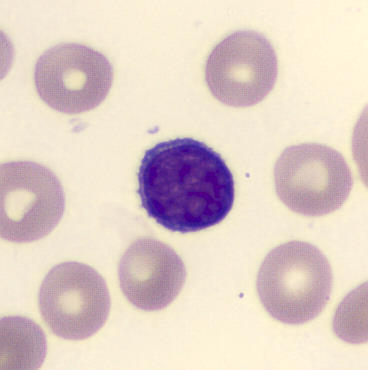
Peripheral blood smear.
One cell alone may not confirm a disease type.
Lymphocyte.